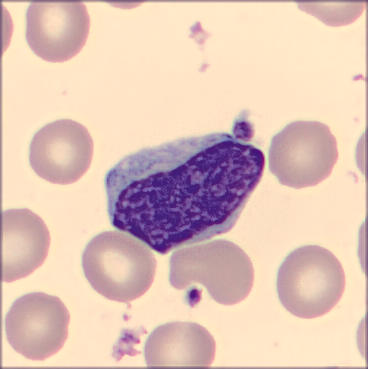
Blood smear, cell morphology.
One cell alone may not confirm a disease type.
The cell is a chronic lymphocytic leukemia cell.